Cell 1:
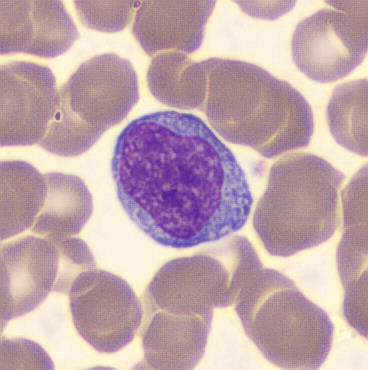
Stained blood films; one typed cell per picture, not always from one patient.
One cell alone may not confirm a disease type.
Hyperbasophilic/activated lymphocyte.
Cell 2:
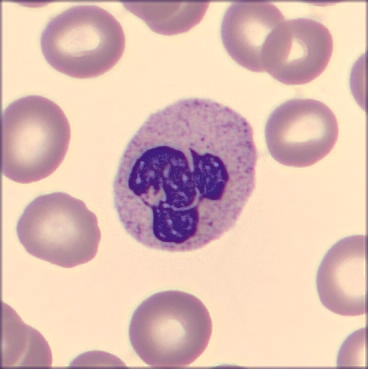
Neutrophil.